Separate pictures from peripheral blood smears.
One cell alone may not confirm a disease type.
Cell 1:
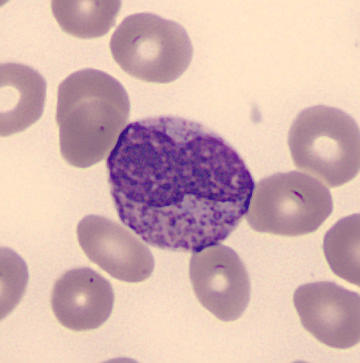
Metamyelocyte.
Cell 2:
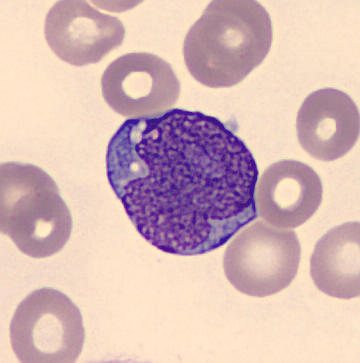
Myeloblast.
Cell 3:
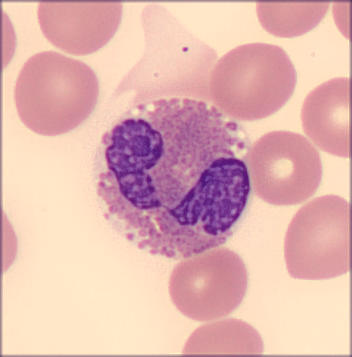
Eosinophil.